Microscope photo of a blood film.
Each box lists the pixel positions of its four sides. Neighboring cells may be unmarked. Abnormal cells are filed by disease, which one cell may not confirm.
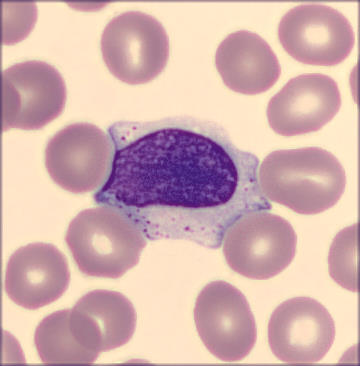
Large granular lymphocyte: left=91, top=113, right=256, bottom=250